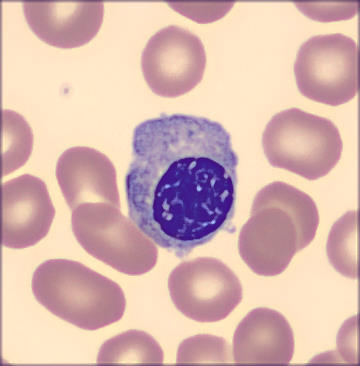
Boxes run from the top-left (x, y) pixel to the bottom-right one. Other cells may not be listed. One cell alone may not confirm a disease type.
Stained blood film.
(124, 112) to (239, 257): erythroblast